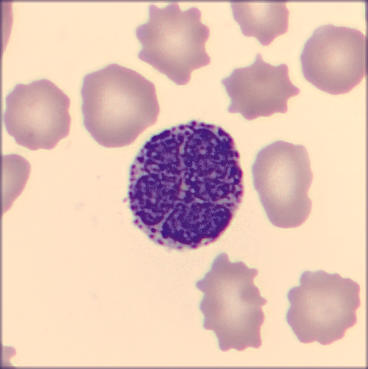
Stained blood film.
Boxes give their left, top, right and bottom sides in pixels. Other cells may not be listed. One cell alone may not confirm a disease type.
Basophil: left=125, top=119, right=245, bottom=252